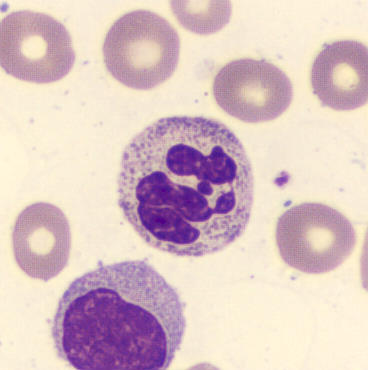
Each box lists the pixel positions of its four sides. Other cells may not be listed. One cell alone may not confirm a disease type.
Blood smear, cell morphology.
Neutrophil: left=116, top=113, right=257, bottom=261